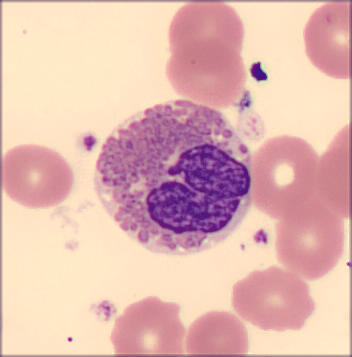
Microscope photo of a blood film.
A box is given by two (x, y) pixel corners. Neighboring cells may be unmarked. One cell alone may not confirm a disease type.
Eosinophil: (94, 97)-(252, 257)